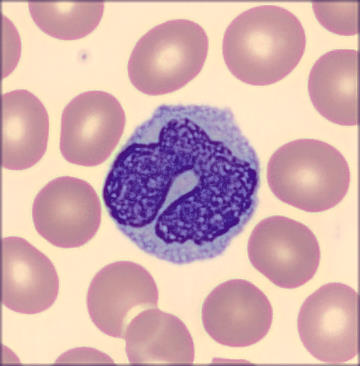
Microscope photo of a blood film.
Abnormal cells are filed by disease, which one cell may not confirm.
This is a monocyte.